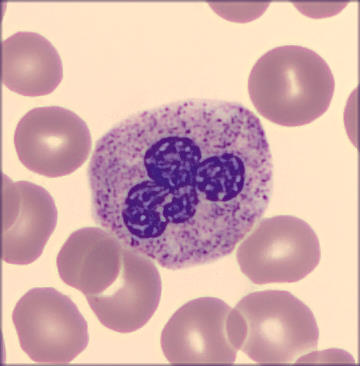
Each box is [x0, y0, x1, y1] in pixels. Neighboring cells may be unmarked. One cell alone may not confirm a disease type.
Microscope photo of a blood film.
Neutrophil: [85, 96, 276, 272]